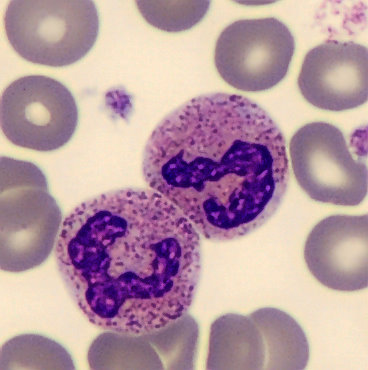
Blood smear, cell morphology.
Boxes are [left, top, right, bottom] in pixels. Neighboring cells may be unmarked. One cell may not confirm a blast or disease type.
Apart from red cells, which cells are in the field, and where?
Neutrophil: [54, 188, 204, 337]
Neutrophil: [141, 89, 291, 242]